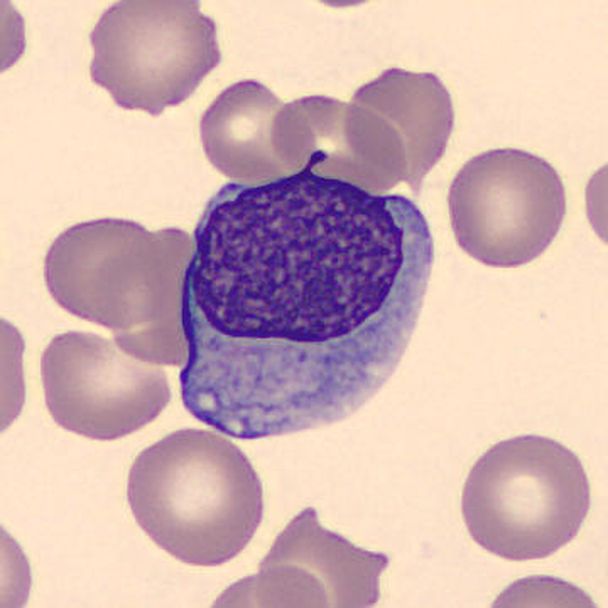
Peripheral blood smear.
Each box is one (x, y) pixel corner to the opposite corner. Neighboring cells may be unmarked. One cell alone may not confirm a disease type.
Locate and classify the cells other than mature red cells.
Lymphocyte: (173, 151) to (437, 440)